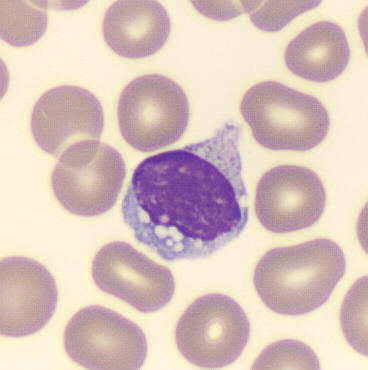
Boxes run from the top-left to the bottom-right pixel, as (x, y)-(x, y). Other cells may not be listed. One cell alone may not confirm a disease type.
Peripheral blood smear.
Large granular lymphocyte: (122, 122)-(250, 263)